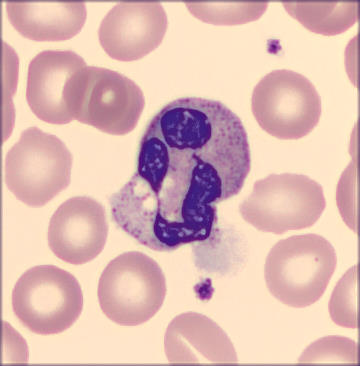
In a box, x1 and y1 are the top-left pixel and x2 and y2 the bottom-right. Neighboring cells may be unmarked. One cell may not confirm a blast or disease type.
Blood smear, cell morphology.
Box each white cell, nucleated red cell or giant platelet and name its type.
Neutrophil: x1=111 y1=95 x2=251 y2=253